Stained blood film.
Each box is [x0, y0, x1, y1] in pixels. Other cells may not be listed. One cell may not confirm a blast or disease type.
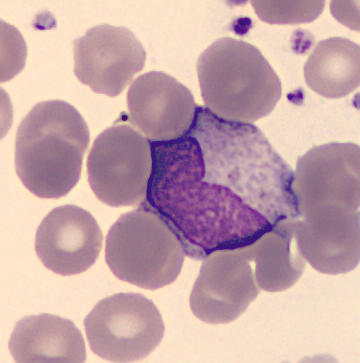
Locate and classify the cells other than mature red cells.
Metamyelocyte: [140, 105, 297, 261]